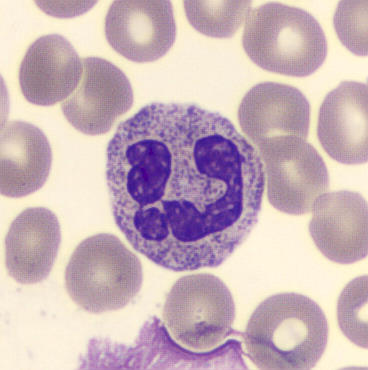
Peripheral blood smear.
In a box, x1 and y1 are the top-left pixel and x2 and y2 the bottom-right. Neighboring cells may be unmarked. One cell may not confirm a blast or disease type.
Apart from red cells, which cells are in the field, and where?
Neutrophil: x1=102 y1=99 x2=266 y2=274